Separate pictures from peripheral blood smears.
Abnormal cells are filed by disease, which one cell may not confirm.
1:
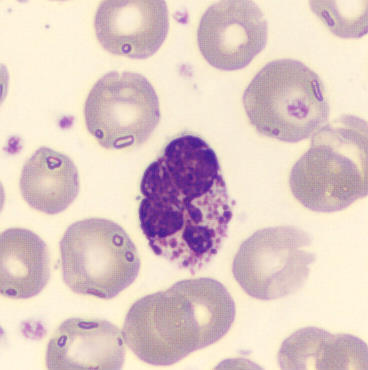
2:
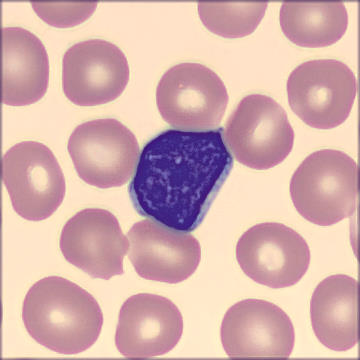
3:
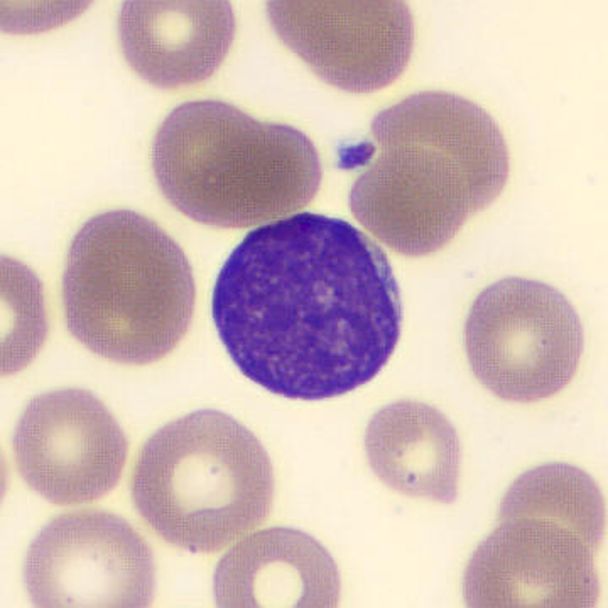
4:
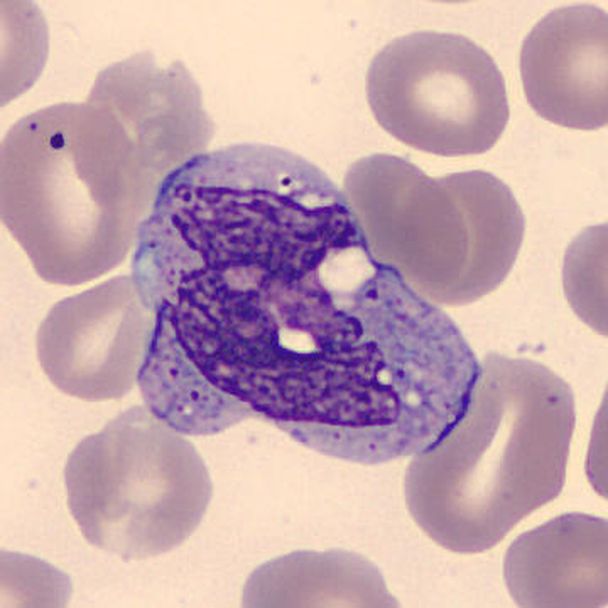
1: basophil
2: chronic lymphocytic leukemia cell
3: undifferentiated blast
4: monocyte